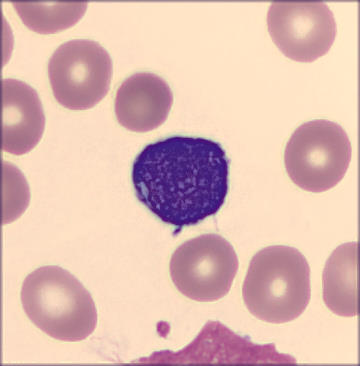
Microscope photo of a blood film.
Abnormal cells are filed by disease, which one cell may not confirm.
Lymphoblast.